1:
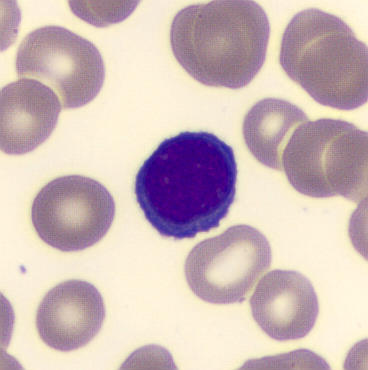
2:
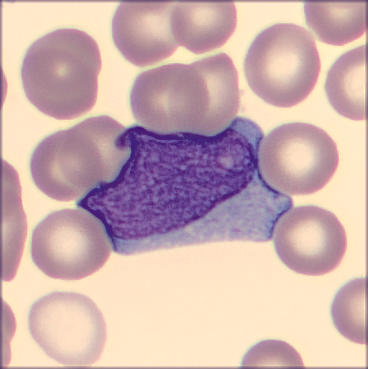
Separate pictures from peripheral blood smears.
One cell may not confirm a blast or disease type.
1: lymphocyte
2: myeloblast